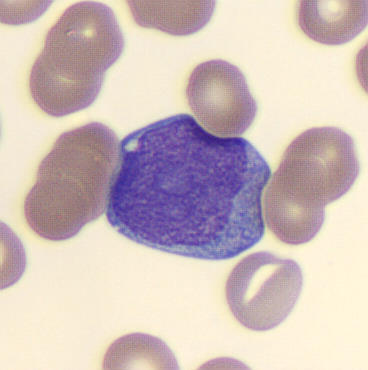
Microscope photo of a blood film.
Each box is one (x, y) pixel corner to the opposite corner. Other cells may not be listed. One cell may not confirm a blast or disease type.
(101, 110) to (275, 263): myeloblast